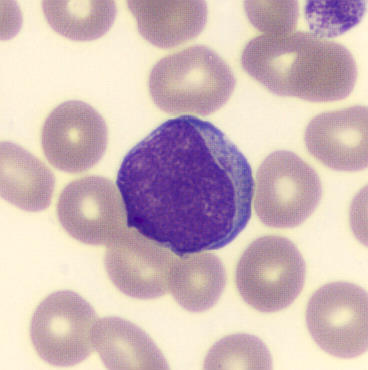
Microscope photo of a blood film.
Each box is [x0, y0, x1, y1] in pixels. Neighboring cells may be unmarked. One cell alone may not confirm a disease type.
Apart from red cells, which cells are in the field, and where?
Myeloblast: [114, 113, 257, 257]